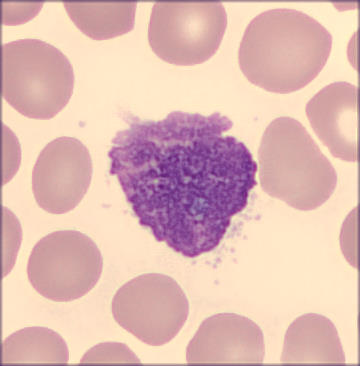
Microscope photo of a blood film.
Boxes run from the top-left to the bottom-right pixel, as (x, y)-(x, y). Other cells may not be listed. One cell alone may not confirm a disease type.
(107, 108)-(257, 258): lysed cell